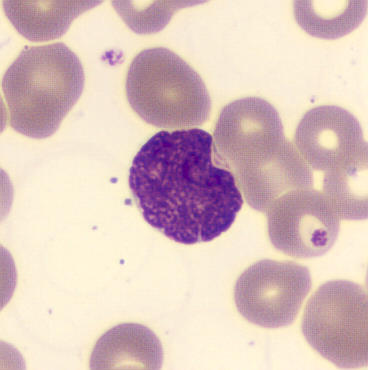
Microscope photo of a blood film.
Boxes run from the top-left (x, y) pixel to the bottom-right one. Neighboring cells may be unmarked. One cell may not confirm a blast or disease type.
Myeloblast: (127, 125) to (242, 246)